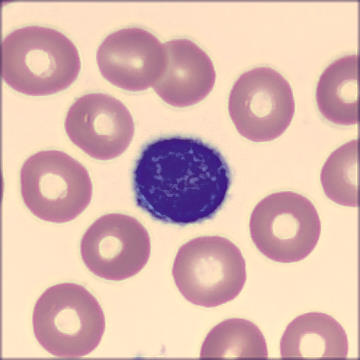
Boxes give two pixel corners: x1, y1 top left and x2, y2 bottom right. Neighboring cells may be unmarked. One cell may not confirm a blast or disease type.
Microscope photo of a blood film.
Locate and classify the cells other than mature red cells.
Chronic lymphocytic leukemia cell: x1=130 y1=132 x2=233 y2=226